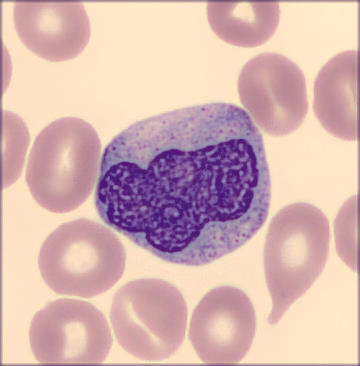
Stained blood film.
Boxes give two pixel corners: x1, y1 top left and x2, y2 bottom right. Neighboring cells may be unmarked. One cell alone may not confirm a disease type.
x1=92 y1=101 x2=272 y2=268: monocyte